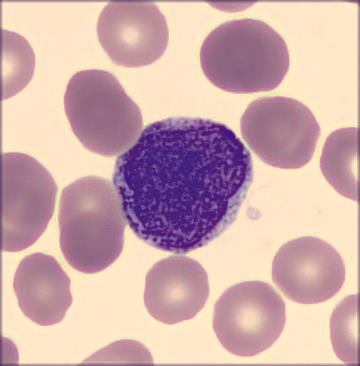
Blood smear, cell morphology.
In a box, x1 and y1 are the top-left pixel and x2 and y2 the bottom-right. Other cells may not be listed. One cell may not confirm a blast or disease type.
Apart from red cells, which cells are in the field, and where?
Acute promyelocytic leukemia (AML-M3) cell: x1=111 y1=115 x2=254 y2=256